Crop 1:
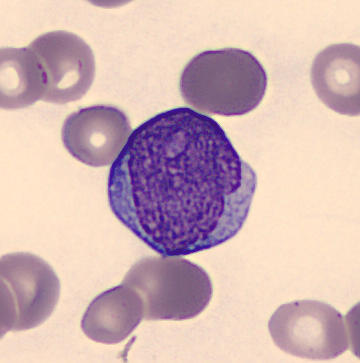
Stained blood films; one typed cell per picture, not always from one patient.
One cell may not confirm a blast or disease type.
Lymphoblast.
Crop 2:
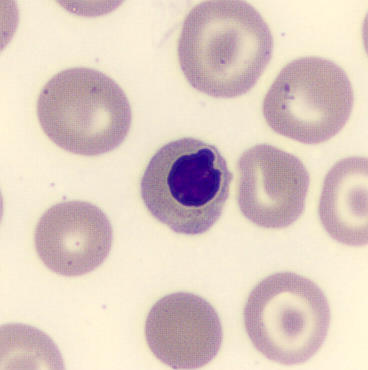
Erythroblast.
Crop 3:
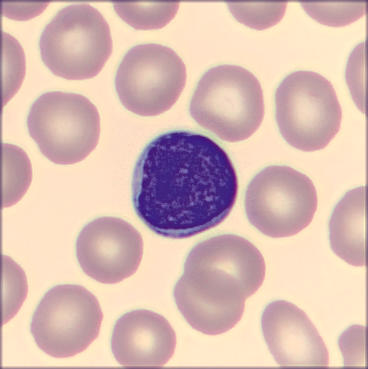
Chronic lymphocytic leukemia cell.